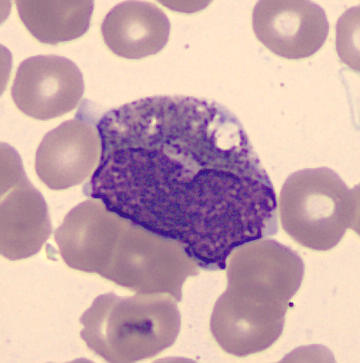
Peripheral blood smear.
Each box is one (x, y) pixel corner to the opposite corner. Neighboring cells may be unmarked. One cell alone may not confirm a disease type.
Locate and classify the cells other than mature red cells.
Monocyte: (85, 91) to (278, 273)